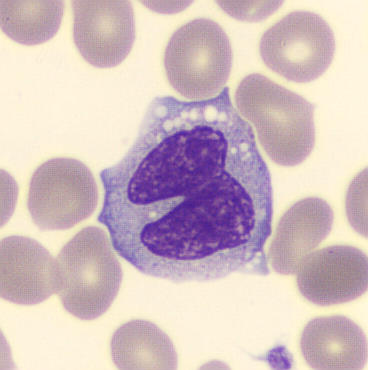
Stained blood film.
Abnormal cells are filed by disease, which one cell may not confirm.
Monocyte.